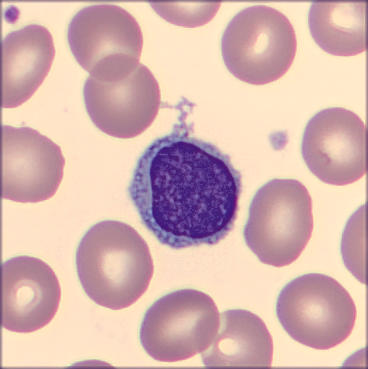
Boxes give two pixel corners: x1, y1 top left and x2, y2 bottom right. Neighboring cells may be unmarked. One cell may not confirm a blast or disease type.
Peripheral blood smear.
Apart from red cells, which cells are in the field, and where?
Lymphocyte: x1=127 y1=131 x2=242 y2=249